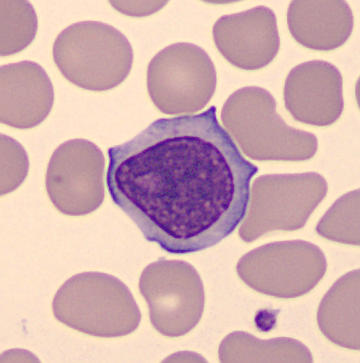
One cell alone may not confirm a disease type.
Microscope photo of a blood film.
Hyperbasophilic/activated lymphocyte.